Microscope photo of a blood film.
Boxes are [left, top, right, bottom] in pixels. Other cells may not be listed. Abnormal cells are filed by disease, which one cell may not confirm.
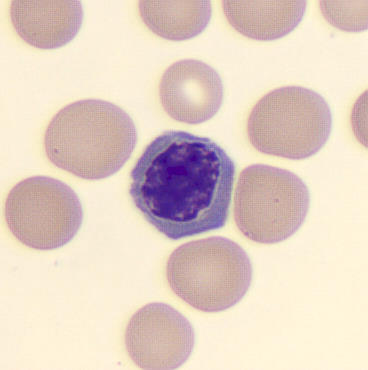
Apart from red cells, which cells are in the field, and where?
Erythroblast: [129, 125, 236, 241]